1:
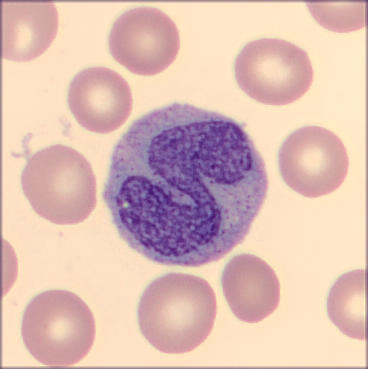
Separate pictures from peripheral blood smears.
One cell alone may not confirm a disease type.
Monocyte.
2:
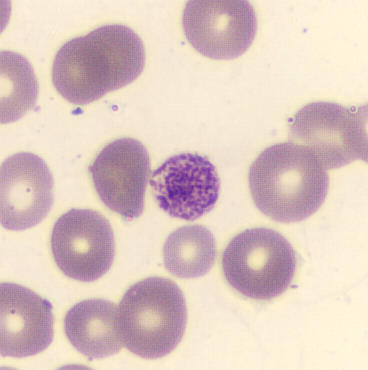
Giant platelet.
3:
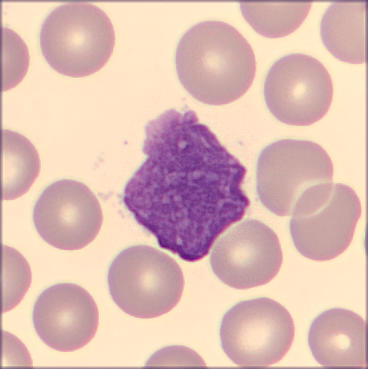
Lysed cell.